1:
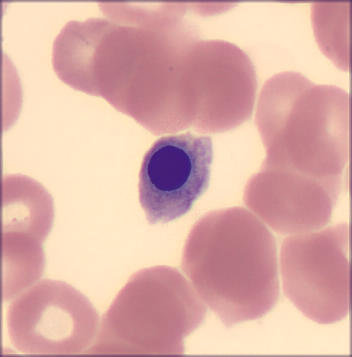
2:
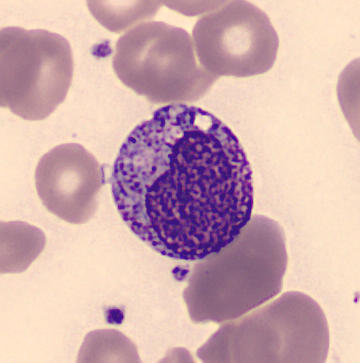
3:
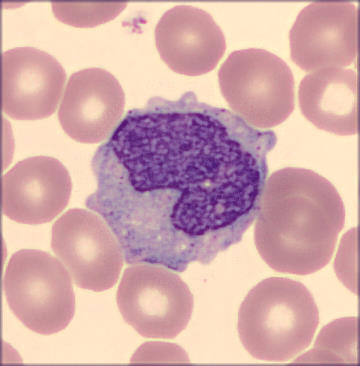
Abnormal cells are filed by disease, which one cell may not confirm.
Stained blood films; one typed cell per picture, not always from one patient.
1: erythroblast
2: myelocyte
3: monocyte